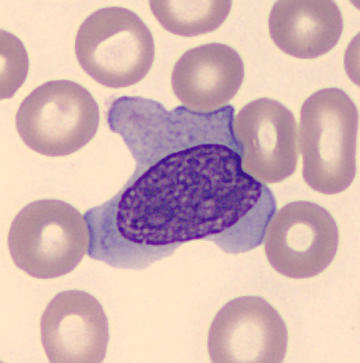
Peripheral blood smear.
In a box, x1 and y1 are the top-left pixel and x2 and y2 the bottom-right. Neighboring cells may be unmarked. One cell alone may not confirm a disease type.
x1=82 y1=98 x2=272 y2=272: hyperbasophilic/activated lymphocyte